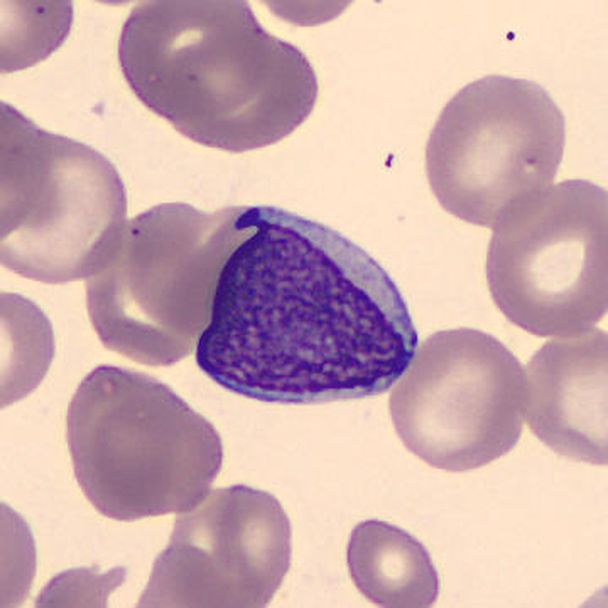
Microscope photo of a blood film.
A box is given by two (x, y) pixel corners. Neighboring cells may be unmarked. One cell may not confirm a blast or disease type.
Myeloblast: (192, 203)-(420, 410)